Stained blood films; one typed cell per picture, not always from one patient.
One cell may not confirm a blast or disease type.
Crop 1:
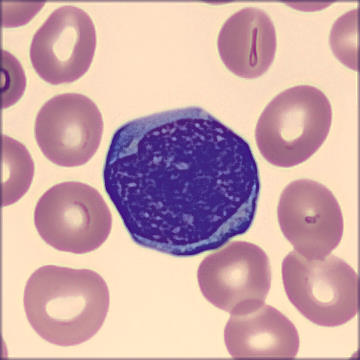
Undifferentiated blast.
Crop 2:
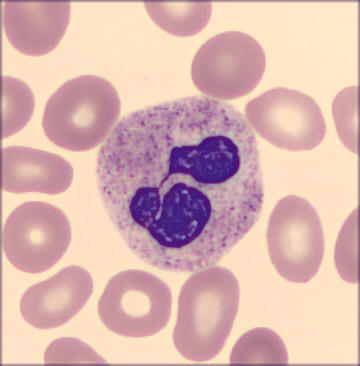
Neutrophil.
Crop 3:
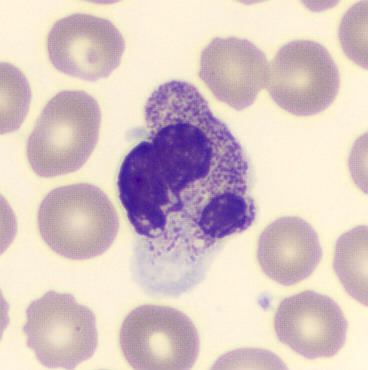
Neutrophil.
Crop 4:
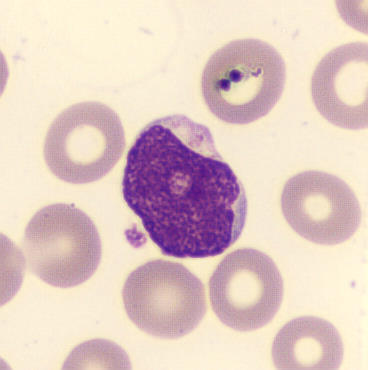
Myeloblast.